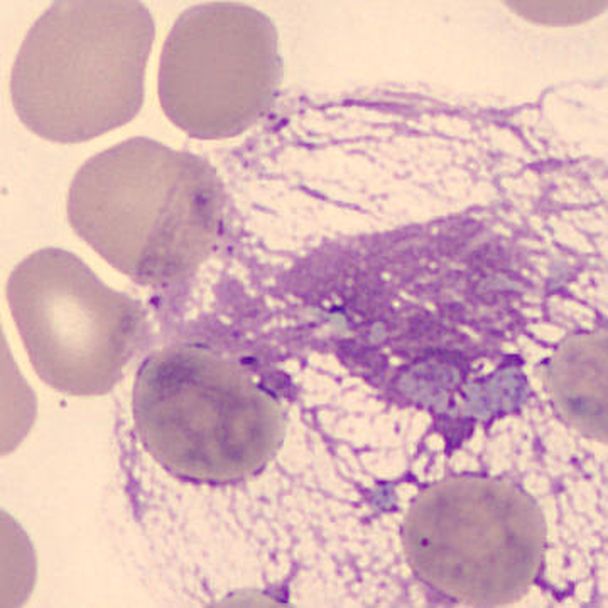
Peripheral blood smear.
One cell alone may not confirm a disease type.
Lysed cell.